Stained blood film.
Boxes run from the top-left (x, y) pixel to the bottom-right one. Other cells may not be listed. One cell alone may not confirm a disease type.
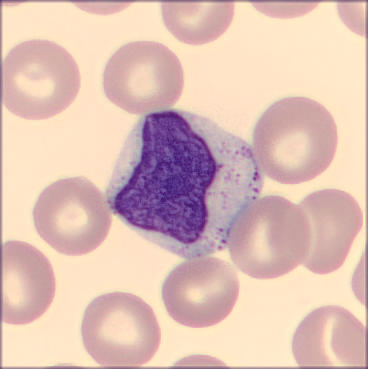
Large granular lymphocyte: (103, 105) to (259, 259)